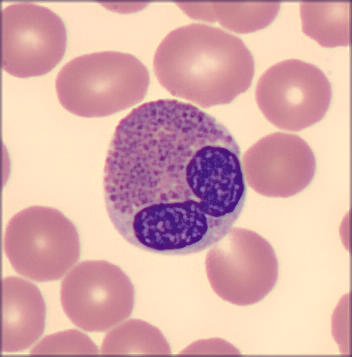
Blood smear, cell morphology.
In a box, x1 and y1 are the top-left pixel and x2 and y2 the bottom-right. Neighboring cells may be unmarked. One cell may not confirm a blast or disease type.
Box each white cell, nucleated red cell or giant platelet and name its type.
Eosinophil: x1=98 y1=97 x2=247 y2=256